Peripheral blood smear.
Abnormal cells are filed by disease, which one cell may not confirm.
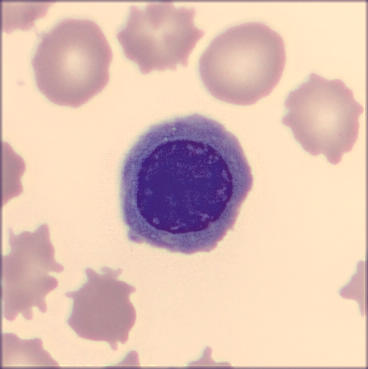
This is an erythroblast.